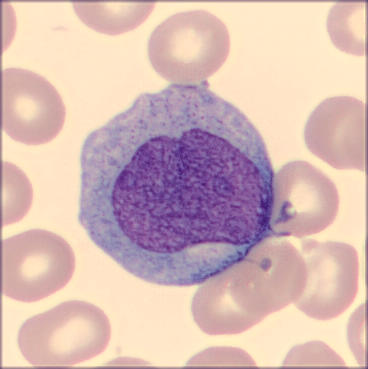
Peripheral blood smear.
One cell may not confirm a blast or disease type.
Monoblast.